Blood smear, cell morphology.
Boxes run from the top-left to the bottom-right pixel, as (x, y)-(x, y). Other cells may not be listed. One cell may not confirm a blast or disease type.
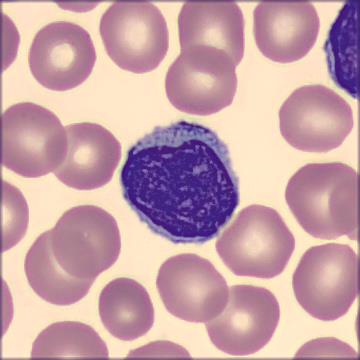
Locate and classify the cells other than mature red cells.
Chronic lymphocytic leukemia cell: (119, 119)-(242, 245)
Chronic lymphocytic leukemia cell: (322, 0)-(359, 108)